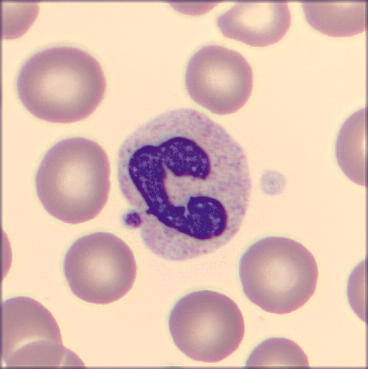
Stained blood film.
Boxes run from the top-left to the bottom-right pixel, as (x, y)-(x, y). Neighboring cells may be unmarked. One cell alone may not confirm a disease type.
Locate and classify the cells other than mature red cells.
Neutrophil: (116, 103)-(251, 263)